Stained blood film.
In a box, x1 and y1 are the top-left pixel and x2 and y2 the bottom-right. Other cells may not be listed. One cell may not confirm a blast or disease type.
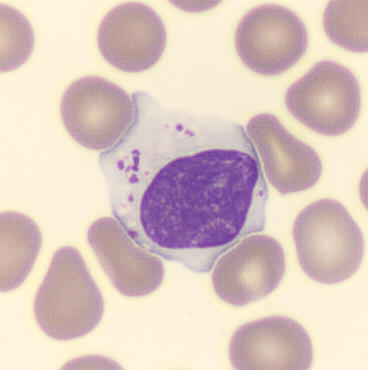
Large granular lymphocyte: x1=121 y1=100 x2=264 y2=277